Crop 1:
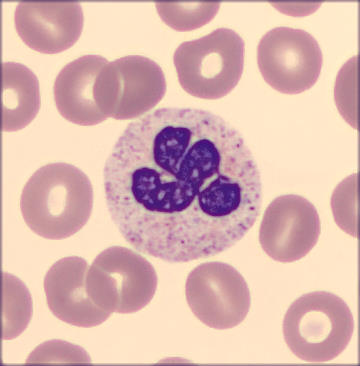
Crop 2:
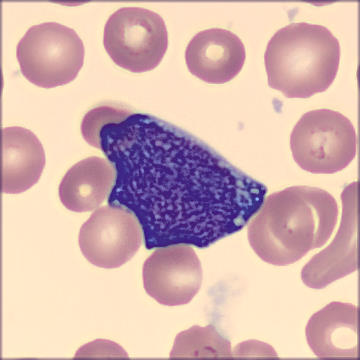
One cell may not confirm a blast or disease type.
Separate pictures from peripheral blood smears.
Crop 1: neutrophil
Crop 2: lymphoblast